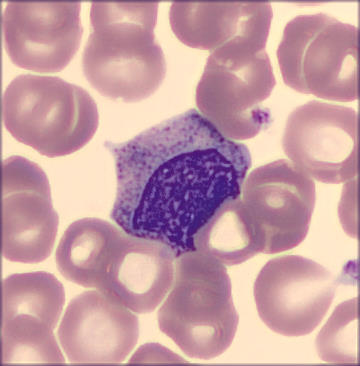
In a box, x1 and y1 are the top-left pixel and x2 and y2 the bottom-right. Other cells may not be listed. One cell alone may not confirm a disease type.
Blood smear, cell morphology.
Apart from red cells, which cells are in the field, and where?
Myelocyte: x1=110 y1=108 x2=250 y2=256